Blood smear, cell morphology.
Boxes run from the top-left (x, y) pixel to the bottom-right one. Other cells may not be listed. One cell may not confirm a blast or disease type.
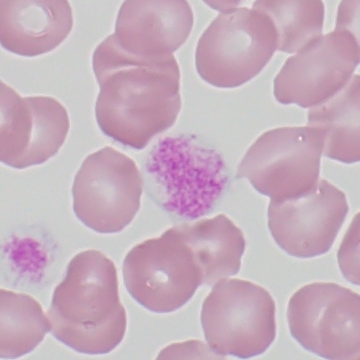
(140, 129) to (230, 221): giant platelet